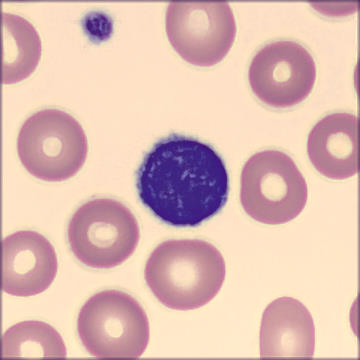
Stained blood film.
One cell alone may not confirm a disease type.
Classified as a chronic lymphocytic leukemia cell.